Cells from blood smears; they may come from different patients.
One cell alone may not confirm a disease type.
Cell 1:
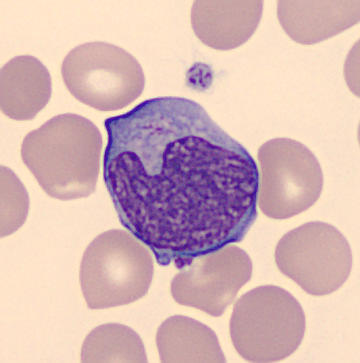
Hyperbasophilic/activated lymphocyte.
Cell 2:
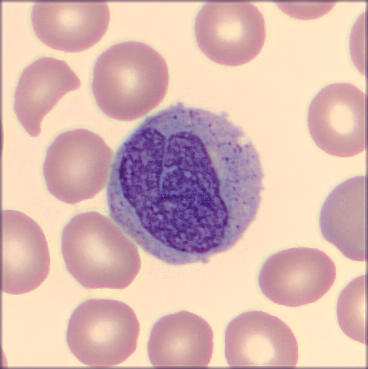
Monocyte.
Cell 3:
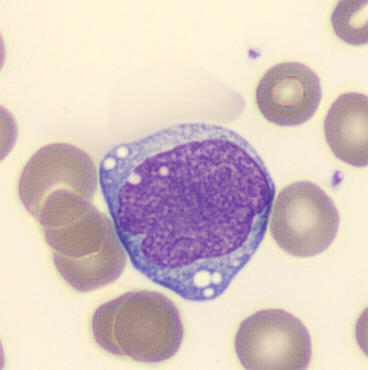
Monoblast.
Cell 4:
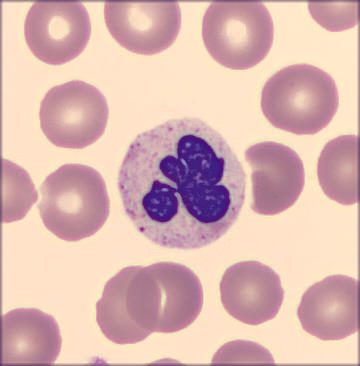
Neutrophil.
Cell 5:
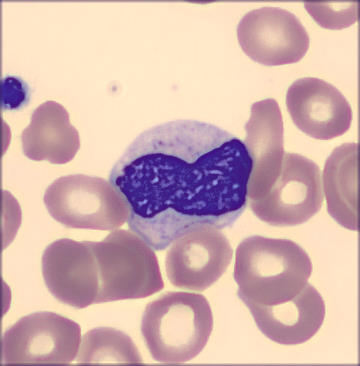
Metamyelocyte.
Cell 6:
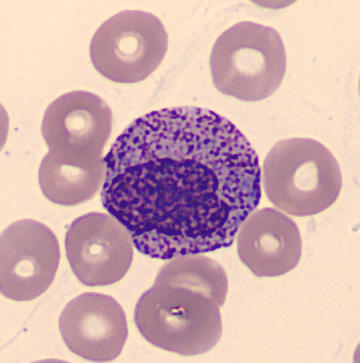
Metamyelocyte.